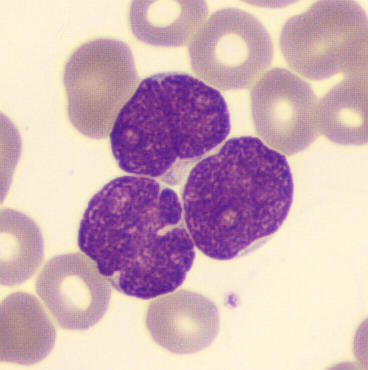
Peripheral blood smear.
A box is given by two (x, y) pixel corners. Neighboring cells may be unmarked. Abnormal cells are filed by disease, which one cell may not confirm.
3 cells are marked: myeloblast (3).
(76, 172)-(195, 300): myeloblast
(110, 67)-(230, 180): myeloblast
(181, 135)-(296, 260): myeloblast